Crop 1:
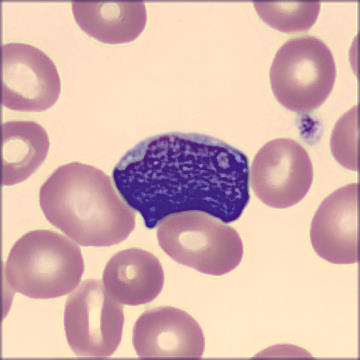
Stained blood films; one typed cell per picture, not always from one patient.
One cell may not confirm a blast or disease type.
Undifferentiated blast.
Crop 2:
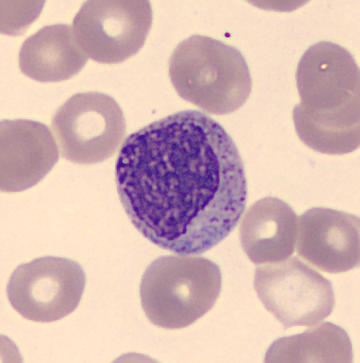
Myelocyte.